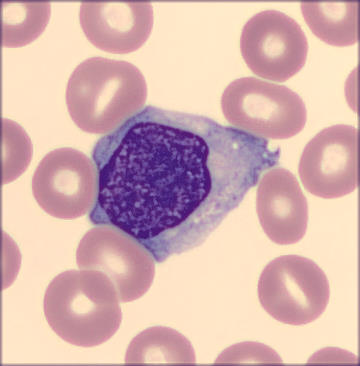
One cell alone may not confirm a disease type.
Blood smear, cell morphology.
Hyperbasophilic/activated lymphocyte.